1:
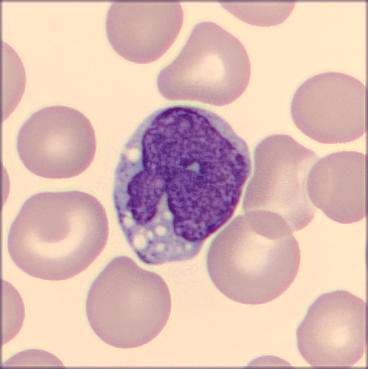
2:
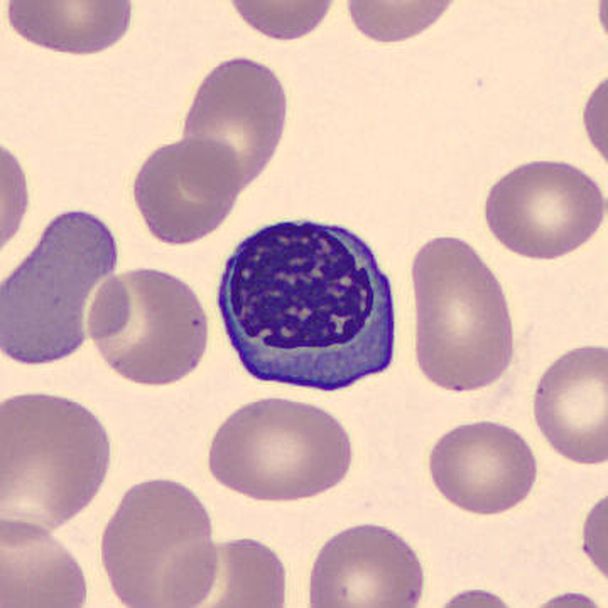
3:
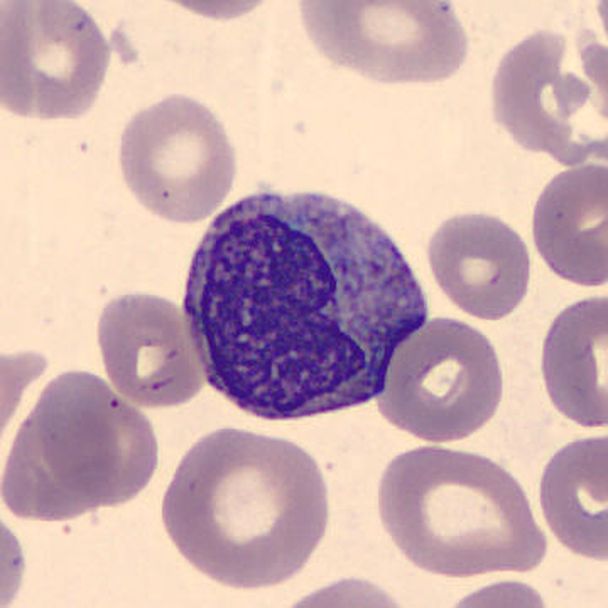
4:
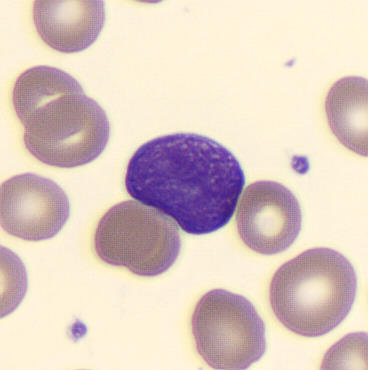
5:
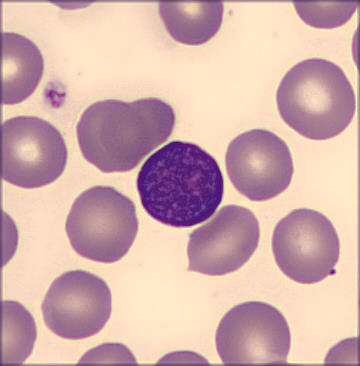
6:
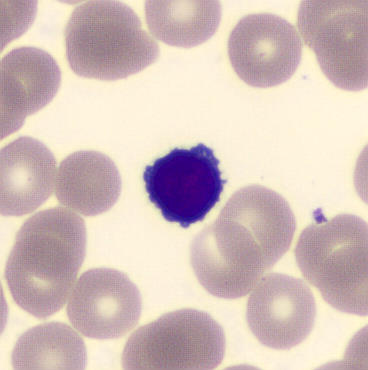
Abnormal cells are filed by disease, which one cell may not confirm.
Separate pictures from peripheral blood smears.
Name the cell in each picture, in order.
1: monocyte
2: erythroblast
3: myelocyte
4: lymphoblast
5: follicular lymphoma cell
6: lymphocyte